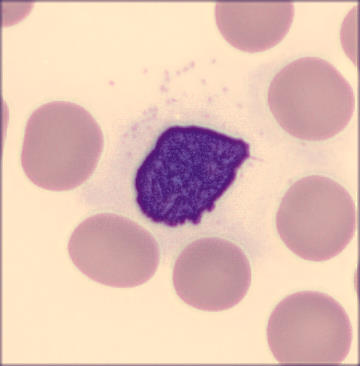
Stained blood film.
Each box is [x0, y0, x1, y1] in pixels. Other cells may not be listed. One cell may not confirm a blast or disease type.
[131, 119, 249, 229]: lysed cell